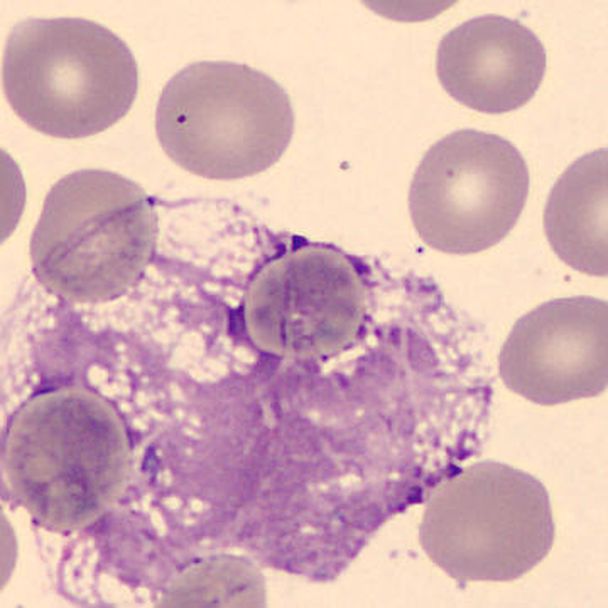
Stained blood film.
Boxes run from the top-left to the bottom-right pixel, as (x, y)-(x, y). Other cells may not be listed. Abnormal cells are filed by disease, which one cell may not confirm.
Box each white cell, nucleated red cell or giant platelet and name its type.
Lysed cell: (11, 189)-(496, 596)